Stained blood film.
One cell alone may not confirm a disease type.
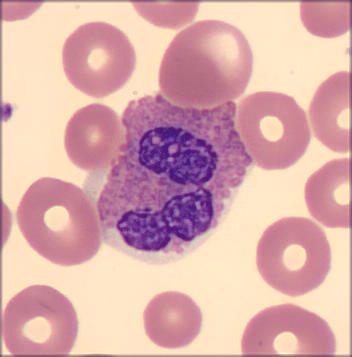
Eosinophil.